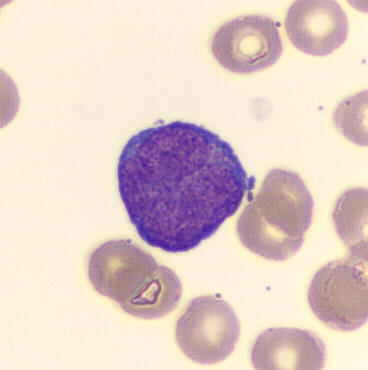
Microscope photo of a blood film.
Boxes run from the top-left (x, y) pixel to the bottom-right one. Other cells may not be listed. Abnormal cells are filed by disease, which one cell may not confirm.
Acute promyelocytic leukemia (AML-M3) cell: (113, 116) to (249, 255)